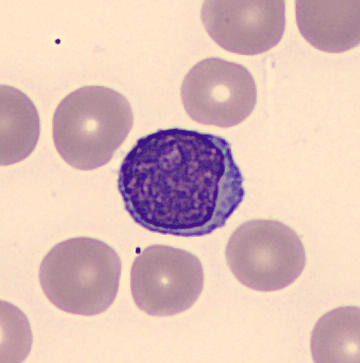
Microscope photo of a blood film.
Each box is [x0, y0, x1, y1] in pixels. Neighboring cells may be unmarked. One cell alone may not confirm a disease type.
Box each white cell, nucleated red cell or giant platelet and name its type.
Chronic lymphocytic leukemia cell: [117, 125, 245, 237]